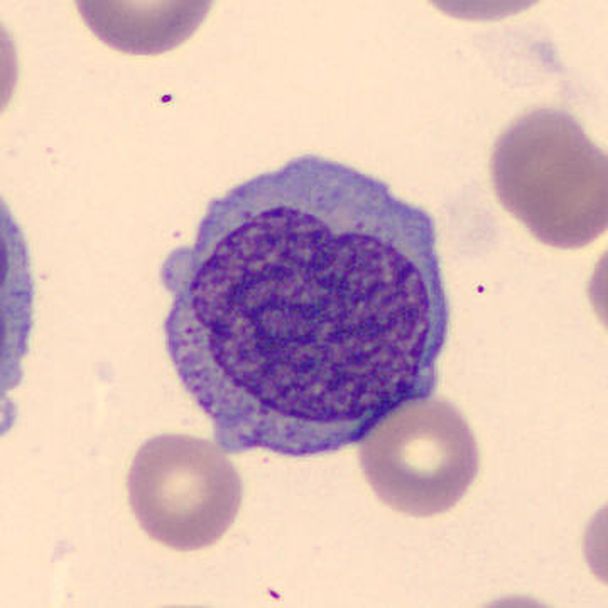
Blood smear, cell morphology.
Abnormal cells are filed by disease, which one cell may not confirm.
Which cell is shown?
Monoblast.